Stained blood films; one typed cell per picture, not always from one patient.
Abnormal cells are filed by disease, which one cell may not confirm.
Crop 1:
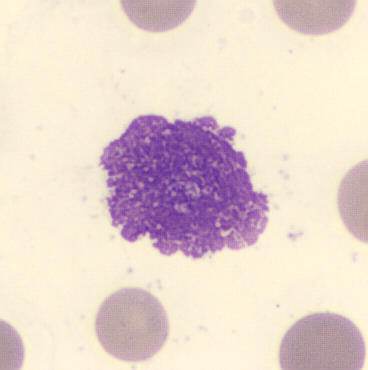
Lysed cell.
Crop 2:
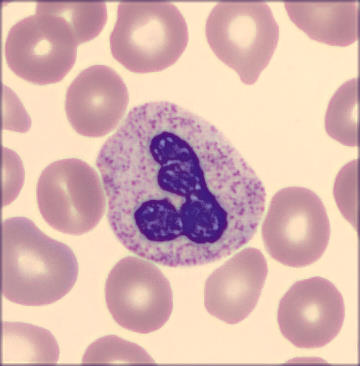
Neutrophil.
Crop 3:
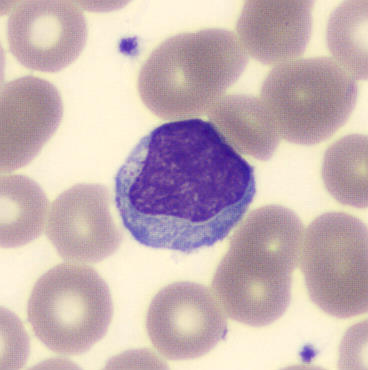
Hyperbasophilic/activated lymphocyte.
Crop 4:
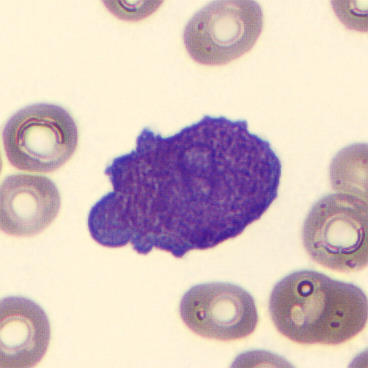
Acute promyelocytic leukemia (AML-M3) cell.